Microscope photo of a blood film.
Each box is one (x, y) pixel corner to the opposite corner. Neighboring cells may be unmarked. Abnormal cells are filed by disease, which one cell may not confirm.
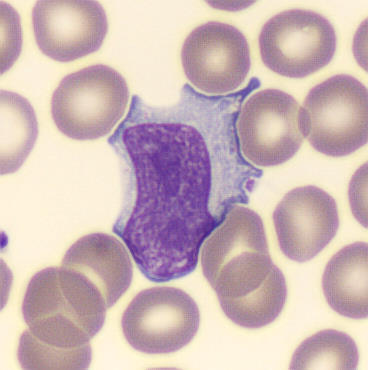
(105, 81) to (259, 284): hyperbasophilic/activated lymphocyte